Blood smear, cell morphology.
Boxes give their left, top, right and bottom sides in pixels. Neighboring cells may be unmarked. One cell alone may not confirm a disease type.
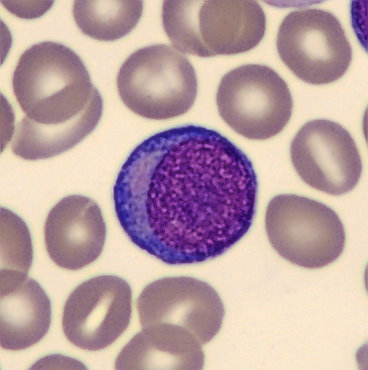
Undifferentiated blast: left=109, top=121, right=261, bottom=267
Undifferentiated blast: left=346, top=0, right=368, bottom=67